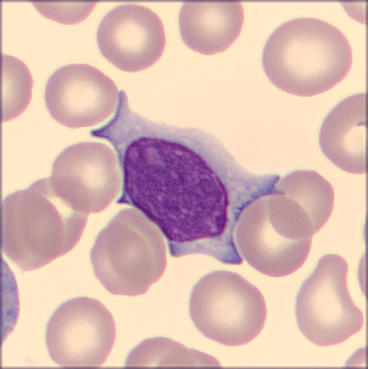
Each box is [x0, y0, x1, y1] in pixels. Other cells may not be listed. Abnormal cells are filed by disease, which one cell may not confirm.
Blood smear, cell morphology.
Hyperbasophilic/activated lymphocyte: [111, 108, 241, 262]